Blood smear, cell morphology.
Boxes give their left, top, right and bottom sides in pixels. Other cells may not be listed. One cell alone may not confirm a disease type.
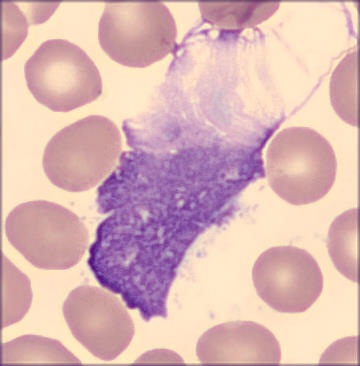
Lysed cell: left=87, top=93, right=261, bottom=322